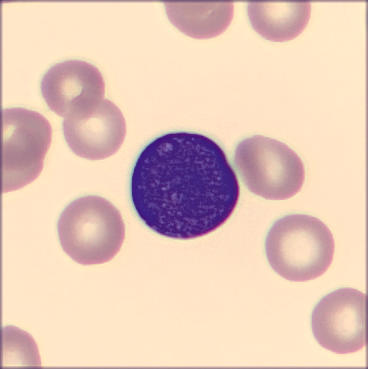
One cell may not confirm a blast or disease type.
Peripheral blood smear.
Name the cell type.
Lymphoblast.